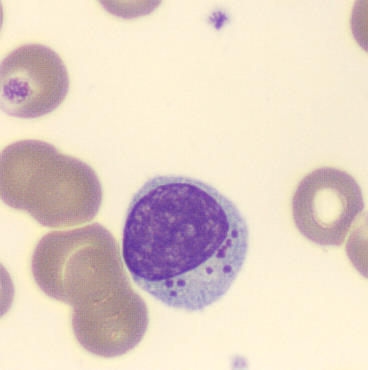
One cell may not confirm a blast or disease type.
Peripheral blood smear.
Large granular lymphocyte.